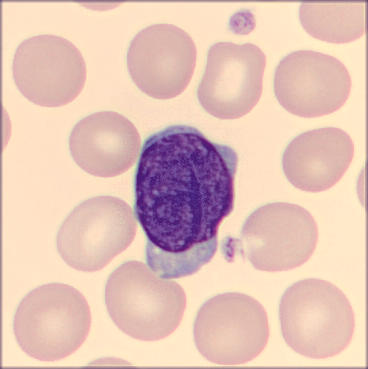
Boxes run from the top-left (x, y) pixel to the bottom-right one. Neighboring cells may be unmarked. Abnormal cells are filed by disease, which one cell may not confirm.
Peripheral blood smear.
Sézary cell: (132, 121) to (236, 278)